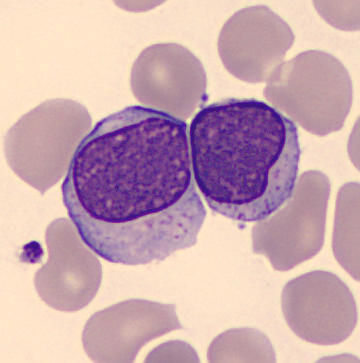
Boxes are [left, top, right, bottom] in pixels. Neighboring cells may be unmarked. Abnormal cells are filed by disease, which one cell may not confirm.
Stained blood film.
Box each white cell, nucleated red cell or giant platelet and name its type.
Large granular lymphocyte: [60, 104, 206, 267]
Large granular lymphocyte: [210, 112, 288, 216]